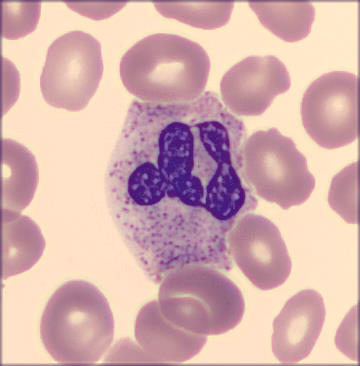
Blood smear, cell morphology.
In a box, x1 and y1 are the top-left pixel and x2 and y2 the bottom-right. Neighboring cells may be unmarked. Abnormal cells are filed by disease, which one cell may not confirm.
Neutrophil: x1=101 y1=88 x2=250 y2=289